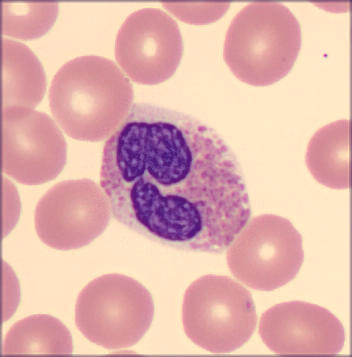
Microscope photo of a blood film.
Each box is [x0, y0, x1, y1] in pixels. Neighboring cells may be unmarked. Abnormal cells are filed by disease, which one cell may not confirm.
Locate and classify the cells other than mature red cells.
Eosinophil: [99, 101, 249, 254]